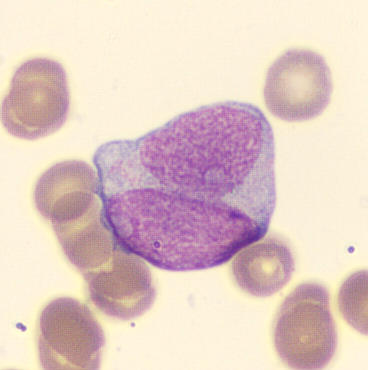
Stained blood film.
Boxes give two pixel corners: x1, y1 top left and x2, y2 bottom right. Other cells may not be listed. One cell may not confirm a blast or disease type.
Acute promyelocytic leukemia (AML-M3) cell: x1=93 y1=99 x2=281 y2=274